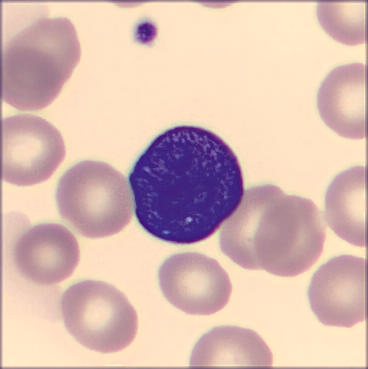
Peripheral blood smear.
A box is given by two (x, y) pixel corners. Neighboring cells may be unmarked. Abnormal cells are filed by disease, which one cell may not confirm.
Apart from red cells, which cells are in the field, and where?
Lymphoblast: (126, 122)-(244, 244)